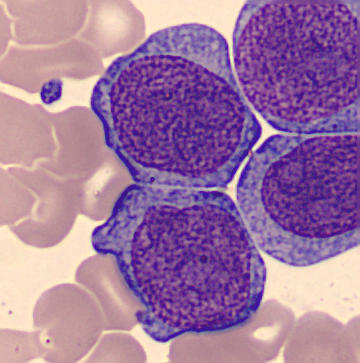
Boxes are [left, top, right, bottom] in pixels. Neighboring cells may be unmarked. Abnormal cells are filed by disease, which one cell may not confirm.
Stained blood film.
3 cells are marked: monoblast (3).
Monoblast: [90, 24, 259, 195]
Monoblast: [90, 177, 269, 343]
Monoblast: [237, 128, 360, 267]